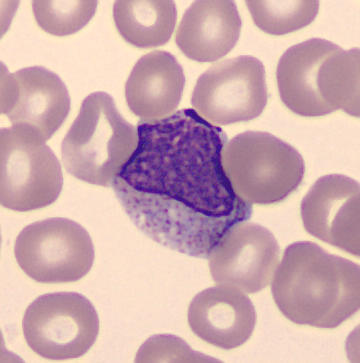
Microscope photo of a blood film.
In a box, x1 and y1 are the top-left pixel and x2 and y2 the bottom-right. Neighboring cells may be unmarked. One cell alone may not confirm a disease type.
Myelocyte: x1=110 y1=107 x2=251 y2=259